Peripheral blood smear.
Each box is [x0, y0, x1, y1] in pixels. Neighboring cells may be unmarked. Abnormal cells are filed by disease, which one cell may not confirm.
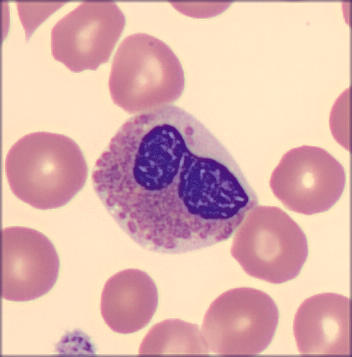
Eosinophil: [91, 104, 254, 256]